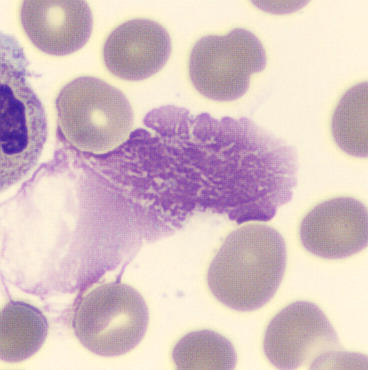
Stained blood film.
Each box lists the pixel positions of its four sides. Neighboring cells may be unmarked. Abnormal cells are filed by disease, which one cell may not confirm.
left=81, top=103, right=302, bottom=243: lysed cell